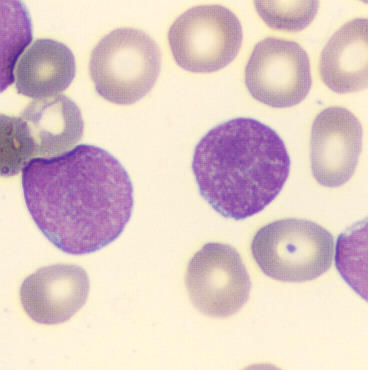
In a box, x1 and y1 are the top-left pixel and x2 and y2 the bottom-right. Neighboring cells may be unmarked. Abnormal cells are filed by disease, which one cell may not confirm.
Blood smear, cell morphology.
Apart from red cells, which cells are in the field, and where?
Lymphoblast: x1=22 y1=140 x2=136 y2=257
Lymphoblast: x1=190 y1=117 x2=292 y2=222